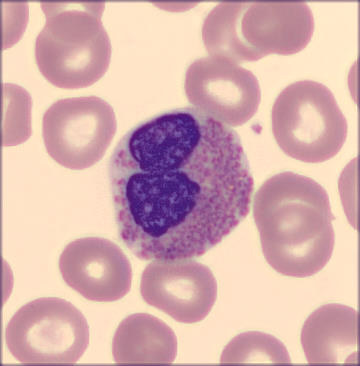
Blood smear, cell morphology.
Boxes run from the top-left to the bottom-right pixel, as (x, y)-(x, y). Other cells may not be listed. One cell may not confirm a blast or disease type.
(107, 109)-(254, 263): eosinophil